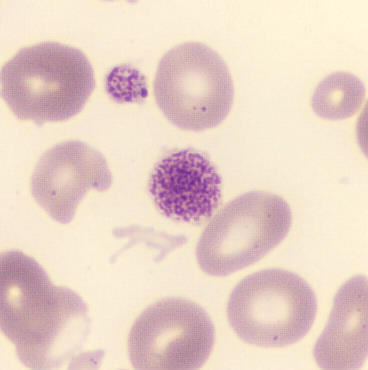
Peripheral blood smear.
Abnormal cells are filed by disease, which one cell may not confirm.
Giant platelet.